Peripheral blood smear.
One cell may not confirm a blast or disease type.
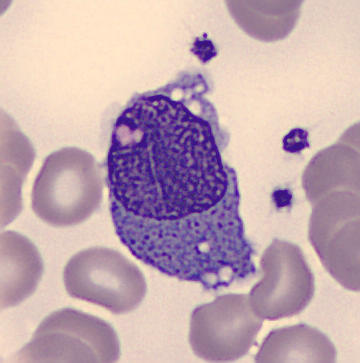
Monoblast.